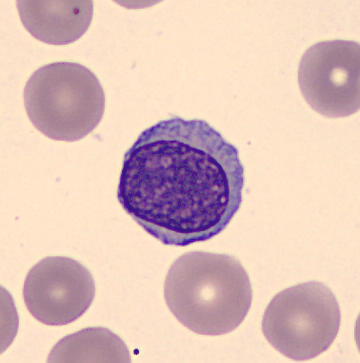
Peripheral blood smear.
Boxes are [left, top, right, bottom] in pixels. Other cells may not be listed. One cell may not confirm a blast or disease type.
Chronic lymphocytic leukemia cell: [117, 114, 247, 247]